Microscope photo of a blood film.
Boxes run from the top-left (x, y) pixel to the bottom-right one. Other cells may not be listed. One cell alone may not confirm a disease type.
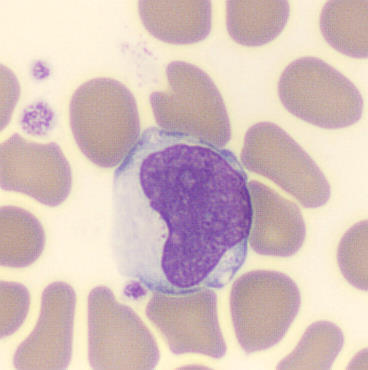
(106, 124) to (255, 298): hyperbasophilic/activated lymphocyte